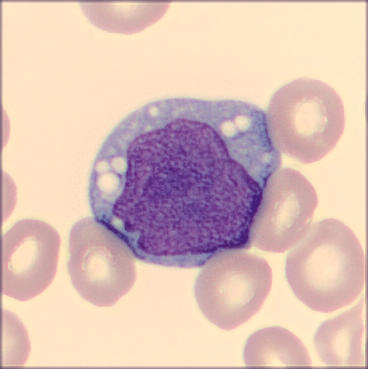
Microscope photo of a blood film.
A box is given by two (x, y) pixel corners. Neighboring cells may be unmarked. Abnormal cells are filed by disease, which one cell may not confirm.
Monoblast: (87, 93)-(280, 271)